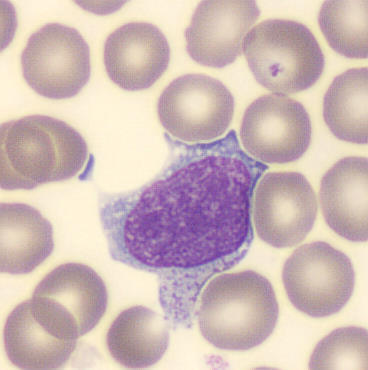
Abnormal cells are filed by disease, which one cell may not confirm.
Peripheral blood smear.
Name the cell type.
This is a large granular lymphocyte.